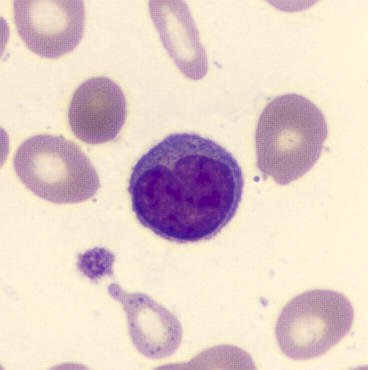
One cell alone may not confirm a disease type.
Microscope photo of a blood film.
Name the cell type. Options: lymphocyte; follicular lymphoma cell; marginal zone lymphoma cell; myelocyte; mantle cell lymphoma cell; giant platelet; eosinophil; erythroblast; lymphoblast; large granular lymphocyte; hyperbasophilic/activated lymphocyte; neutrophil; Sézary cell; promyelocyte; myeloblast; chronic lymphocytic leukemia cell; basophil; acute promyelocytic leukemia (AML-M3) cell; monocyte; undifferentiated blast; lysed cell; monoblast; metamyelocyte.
The cell is a lymphocyte.